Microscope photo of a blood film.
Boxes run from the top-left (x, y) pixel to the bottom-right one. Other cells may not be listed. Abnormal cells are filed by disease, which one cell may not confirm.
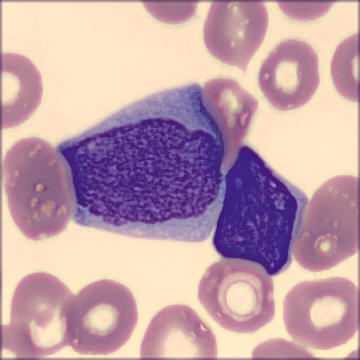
(59, 82) to (242, 247): undifferentiated blast
(216, 142) to (318, 256): undifferentiated blast